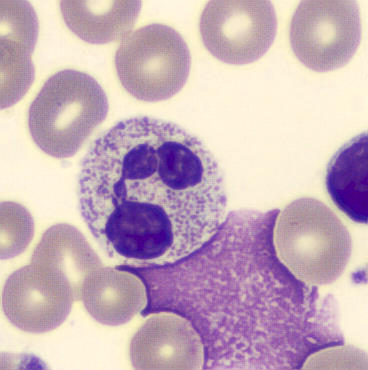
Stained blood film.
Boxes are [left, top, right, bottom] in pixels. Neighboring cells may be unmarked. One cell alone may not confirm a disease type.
[75, 114, 229, 264]: neutrophil